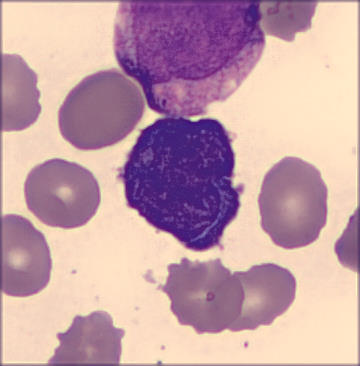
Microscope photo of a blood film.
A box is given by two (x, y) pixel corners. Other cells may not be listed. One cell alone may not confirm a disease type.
Acute promyelocytic leukemia (AML-M3) cell: (105, 2)-(264, 111)
Acute promyelocytic leukemia (AML-M3) cell: (120, 111)-(241, 253)